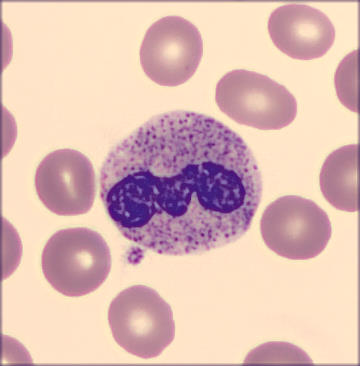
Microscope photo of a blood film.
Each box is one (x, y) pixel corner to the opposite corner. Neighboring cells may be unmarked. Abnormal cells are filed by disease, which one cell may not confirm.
(99, 106) to (264, 256): neutrophil